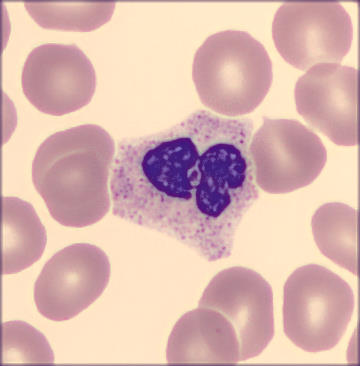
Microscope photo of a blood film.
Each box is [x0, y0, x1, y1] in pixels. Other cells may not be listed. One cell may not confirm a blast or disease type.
[111, 109, 258, 262]: neutrophil